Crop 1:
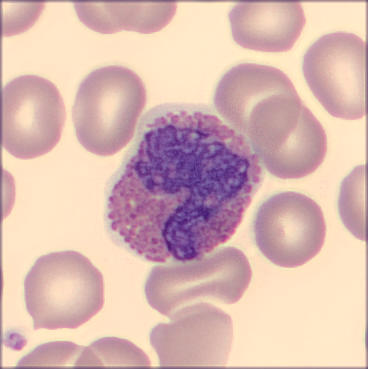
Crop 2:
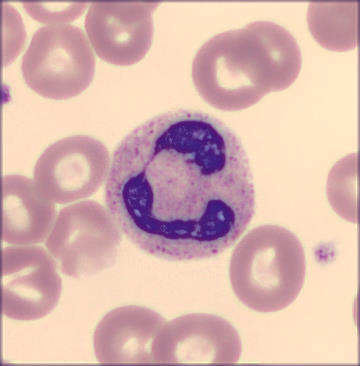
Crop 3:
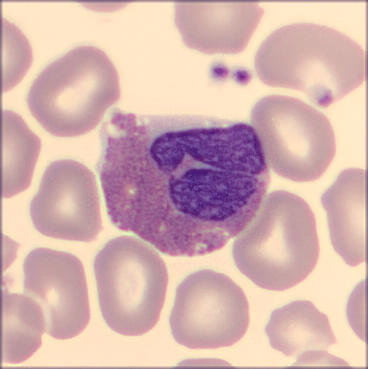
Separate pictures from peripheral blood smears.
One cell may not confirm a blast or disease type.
Crop 1: eosinophil
Crop 2: neutrophil
Crop 3: eosinophil